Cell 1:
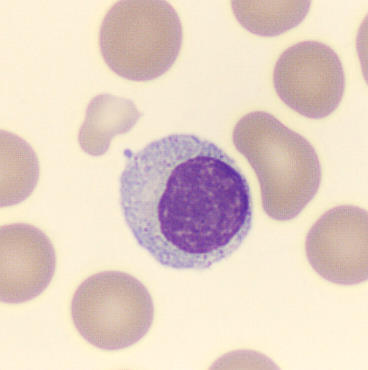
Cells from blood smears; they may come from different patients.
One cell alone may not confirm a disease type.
Large granular lymphocyte.
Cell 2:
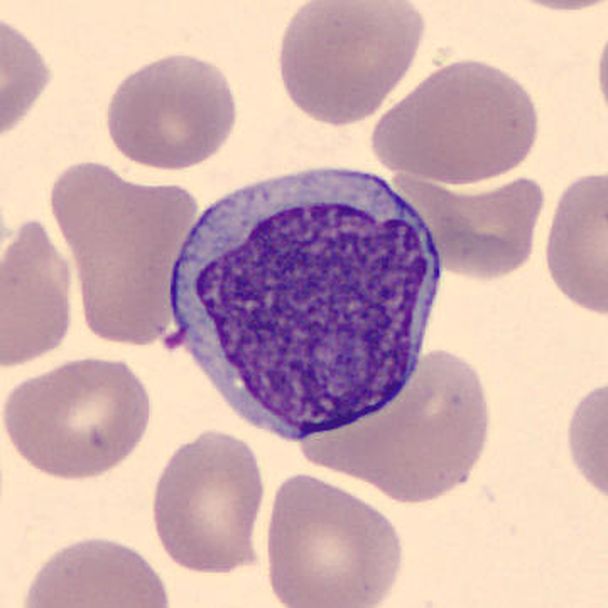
Hyperbasophilic/activated lymphocyte.